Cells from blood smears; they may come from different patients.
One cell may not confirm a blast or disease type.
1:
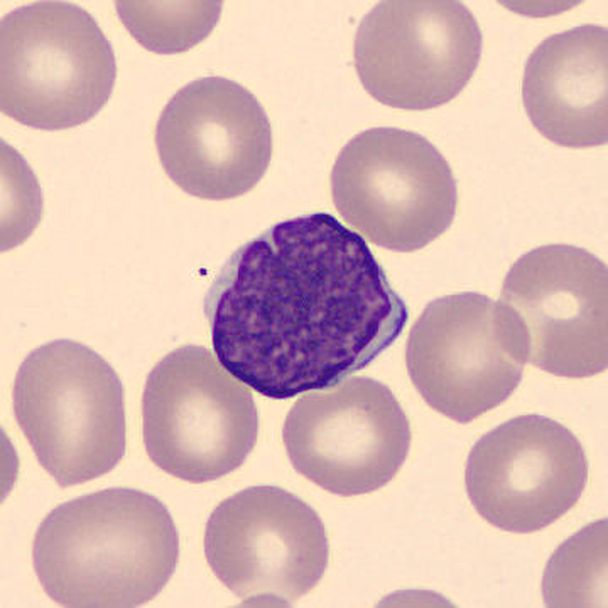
Follicular lymphoma cell.
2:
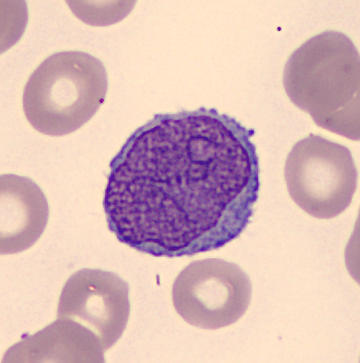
Mantle cell lymphoma cell.
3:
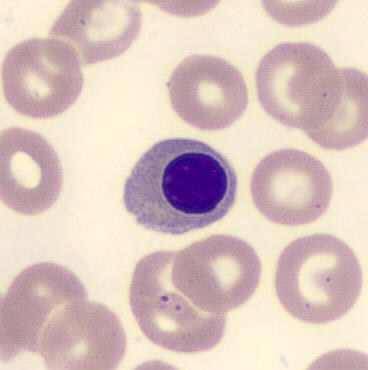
Erythroblast.
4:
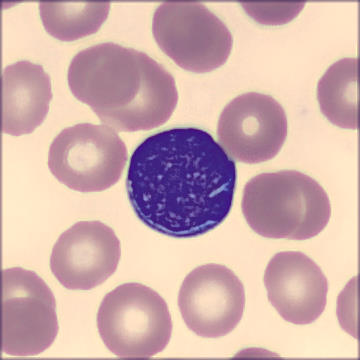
Undifferentiated blast.
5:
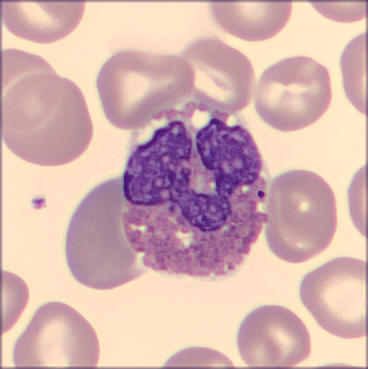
Eosinophil.
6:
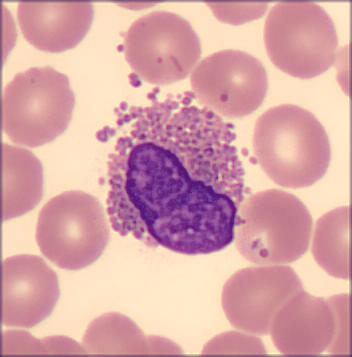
Eosinophil.